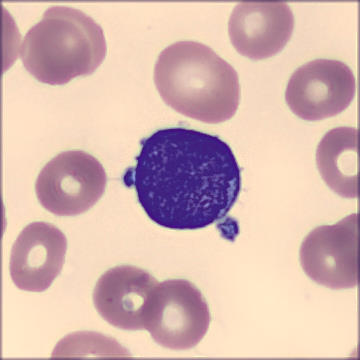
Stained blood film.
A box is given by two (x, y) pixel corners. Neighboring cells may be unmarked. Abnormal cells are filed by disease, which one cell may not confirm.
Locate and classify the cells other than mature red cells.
Undifferentiated blast: (129, 123)-(242, 230)